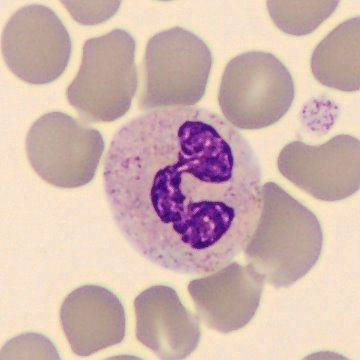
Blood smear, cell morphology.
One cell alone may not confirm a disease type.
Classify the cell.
Neutrophil.